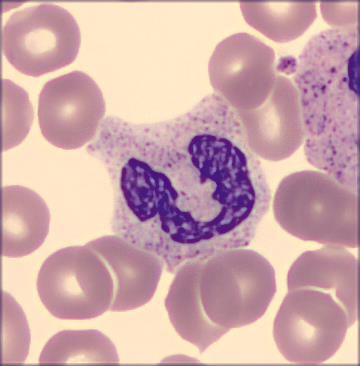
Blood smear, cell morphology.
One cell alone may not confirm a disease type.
The cell is a neutrophil.